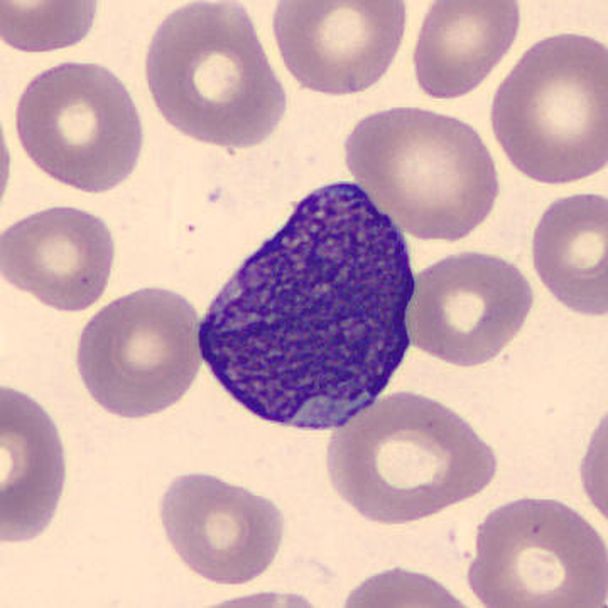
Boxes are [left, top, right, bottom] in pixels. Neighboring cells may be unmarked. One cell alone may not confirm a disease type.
Microscope photo of a blood film.
[144, 165, 424, 437]: myeloblast